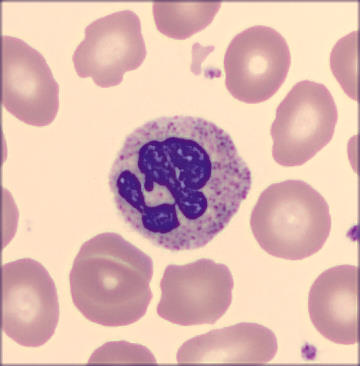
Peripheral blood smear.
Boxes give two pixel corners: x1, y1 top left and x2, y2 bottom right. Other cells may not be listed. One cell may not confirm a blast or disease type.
x1=108 y1=114 x2=251 y2=254: neutrophil